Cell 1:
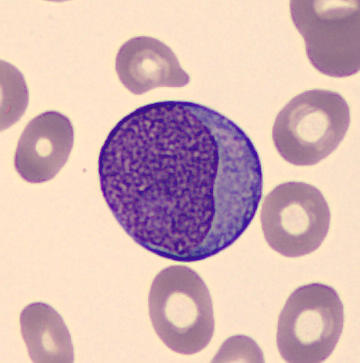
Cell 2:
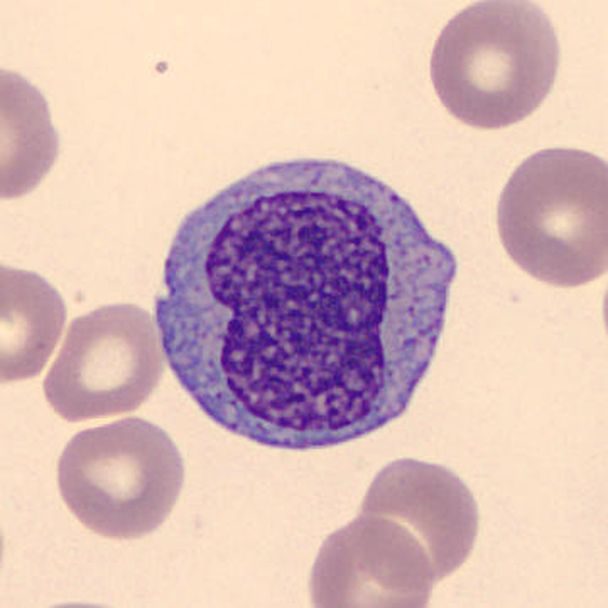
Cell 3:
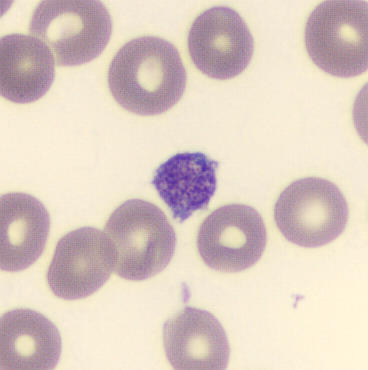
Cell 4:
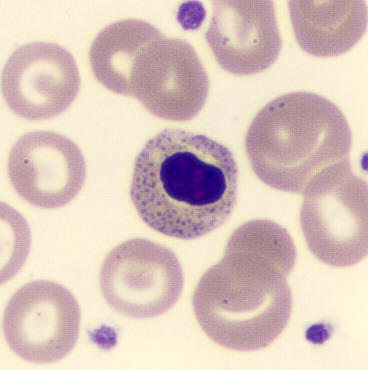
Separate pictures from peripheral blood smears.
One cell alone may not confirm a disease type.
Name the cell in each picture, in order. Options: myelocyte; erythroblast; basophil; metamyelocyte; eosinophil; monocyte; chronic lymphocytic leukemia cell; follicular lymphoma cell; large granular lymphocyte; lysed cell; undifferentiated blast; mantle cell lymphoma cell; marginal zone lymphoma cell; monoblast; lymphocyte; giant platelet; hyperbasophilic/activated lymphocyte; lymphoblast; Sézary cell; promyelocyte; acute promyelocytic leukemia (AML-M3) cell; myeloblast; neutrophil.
Cell 1: myeloblast
Cell 2: monoblast
Cell 3: giant platelet
Cell 4: erythroblast